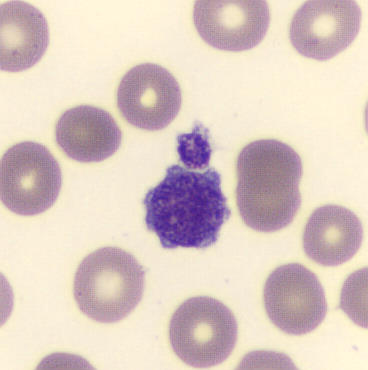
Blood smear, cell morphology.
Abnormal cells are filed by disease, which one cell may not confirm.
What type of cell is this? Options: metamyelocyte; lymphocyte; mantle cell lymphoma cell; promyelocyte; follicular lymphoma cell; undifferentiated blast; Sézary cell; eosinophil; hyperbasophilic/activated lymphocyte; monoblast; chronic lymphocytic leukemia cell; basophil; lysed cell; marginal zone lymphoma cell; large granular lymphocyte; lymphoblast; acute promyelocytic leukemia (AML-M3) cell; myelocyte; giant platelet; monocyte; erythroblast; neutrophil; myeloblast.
This is a giant platelet.